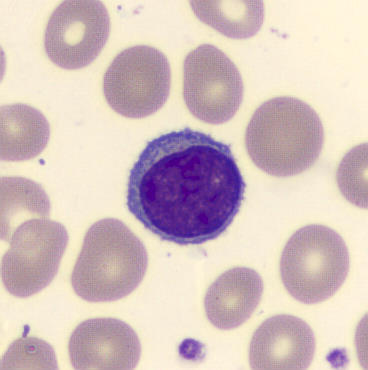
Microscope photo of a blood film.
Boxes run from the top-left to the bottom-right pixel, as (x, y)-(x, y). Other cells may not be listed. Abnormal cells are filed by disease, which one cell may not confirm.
Lymphocyte: (125, 125)-(247, 247)